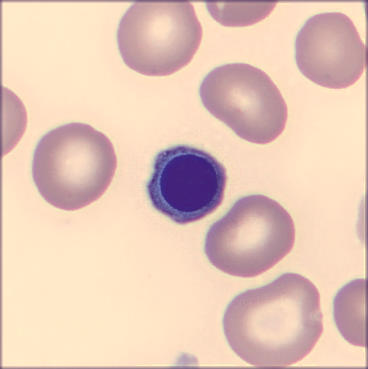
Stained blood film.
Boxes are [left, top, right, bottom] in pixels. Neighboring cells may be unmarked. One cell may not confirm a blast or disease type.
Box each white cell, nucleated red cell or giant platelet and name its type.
Erythroblast: [143, 142, 228, 225]